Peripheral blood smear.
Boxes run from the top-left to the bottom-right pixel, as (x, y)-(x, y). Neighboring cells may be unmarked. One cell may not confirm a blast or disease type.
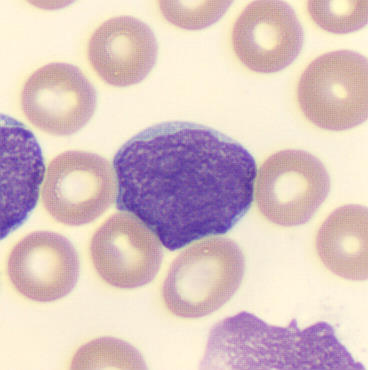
Lymphoblast: (109, 115)-(259, 250)